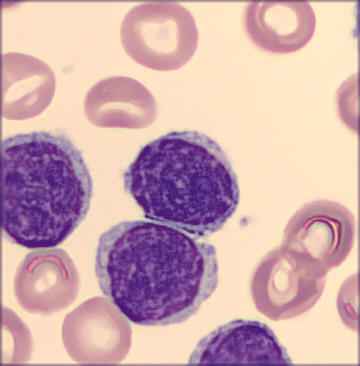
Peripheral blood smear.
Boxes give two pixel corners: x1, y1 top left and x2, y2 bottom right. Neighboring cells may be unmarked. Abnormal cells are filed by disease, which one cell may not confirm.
x1=93 y1=218 x2=219 y2=327: chronic lymphocytic leukemia cell
x1=123 y1=127 x2=240 y2=235: chronic lymphocytic leukemia cell
x1=181 y1=319 x2=302 y2=364: chronic lymphocytic leukemia cell
3 cells are marked: chronic lymphocytic leukemia cell (3).